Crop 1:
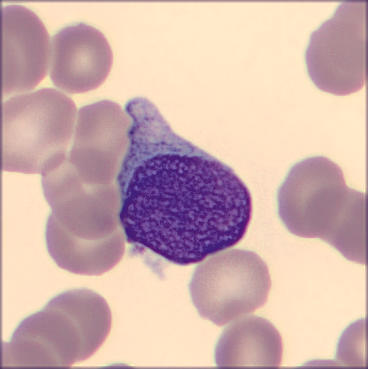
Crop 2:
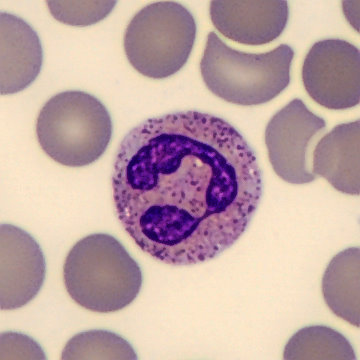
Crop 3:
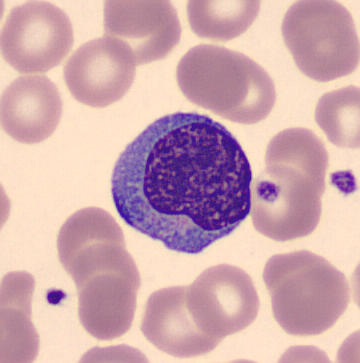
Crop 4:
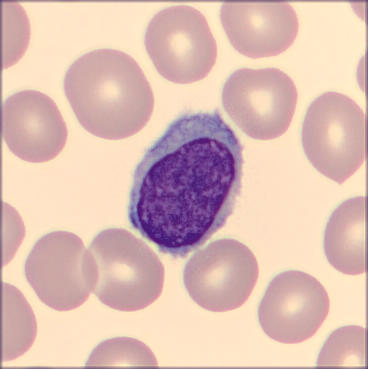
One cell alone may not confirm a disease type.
Stained blood films; one typed cell per picture, not always from one patient.
Crop 1: myeloblast
Crop 2: neutrophil
Crop 3: hyperbasophilic/activated lymphocyte
Crop 4: chronic lymphocytic leukemia cell